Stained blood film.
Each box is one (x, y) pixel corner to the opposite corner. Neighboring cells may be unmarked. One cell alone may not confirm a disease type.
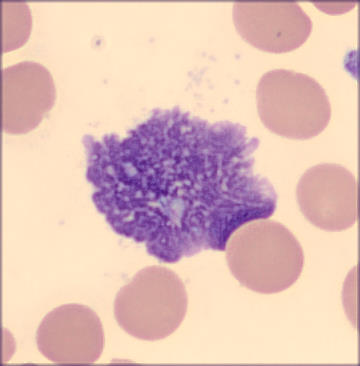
Lysed cell: (81, 104) to (272, 264)